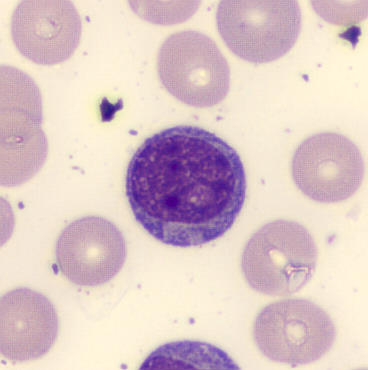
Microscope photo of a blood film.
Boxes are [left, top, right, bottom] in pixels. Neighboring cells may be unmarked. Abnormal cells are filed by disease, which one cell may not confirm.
Lymphoblast: [123, 123, 250, 250]